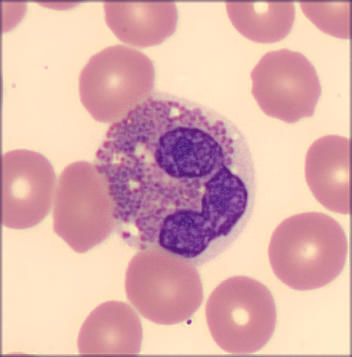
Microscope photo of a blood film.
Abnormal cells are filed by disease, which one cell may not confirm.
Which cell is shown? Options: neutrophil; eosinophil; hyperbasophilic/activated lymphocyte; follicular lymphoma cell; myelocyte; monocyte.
This is an eosinophil.